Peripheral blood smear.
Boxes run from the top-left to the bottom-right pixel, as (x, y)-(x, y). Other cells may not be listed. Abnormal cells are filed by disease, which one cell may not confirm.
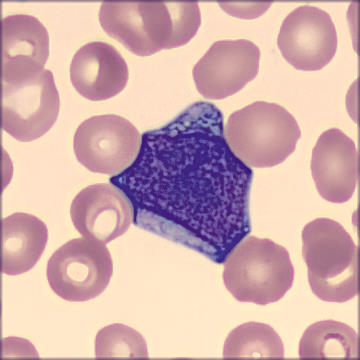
Lymphoblast: (114, 100)-(254, 264)